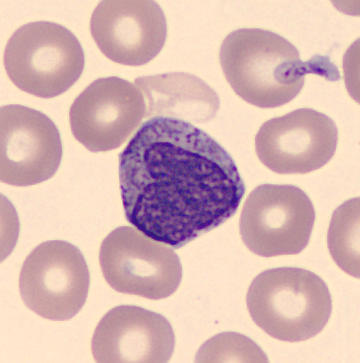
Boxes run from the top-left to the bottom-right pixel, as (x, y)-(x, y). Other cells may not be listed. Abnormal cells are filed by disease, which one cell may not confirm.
Microscope photo of a blood film.
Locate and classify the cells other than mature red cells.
Myelocyte: (116, 116)-(245, 249)